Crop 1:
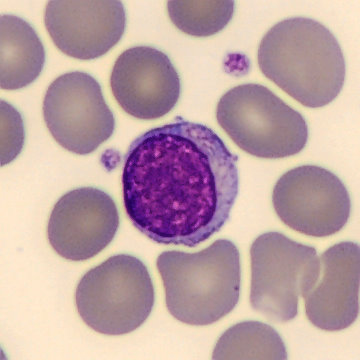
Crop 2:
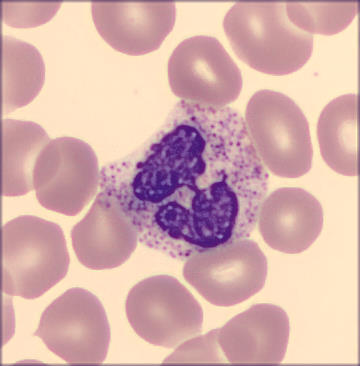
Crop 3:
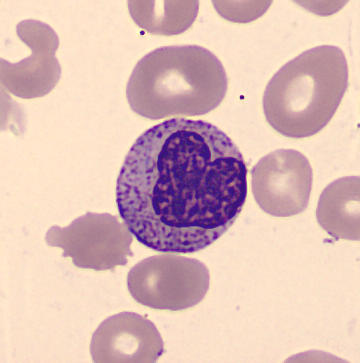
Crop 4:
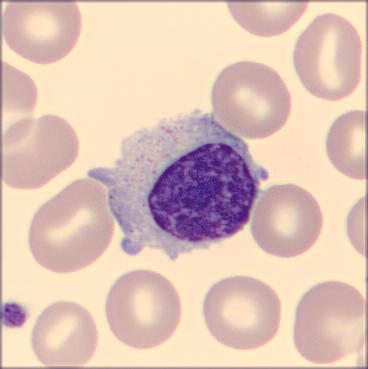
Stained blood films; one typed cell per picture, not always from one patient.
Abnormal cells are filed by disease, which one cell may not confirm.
Crop 1: lymphocyte
Crop 2: neutrophil
Crop 3: metamyelocyte
Crop 4: large granular lymphocyte